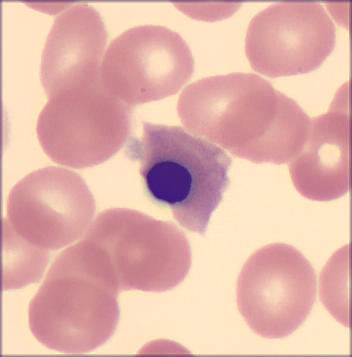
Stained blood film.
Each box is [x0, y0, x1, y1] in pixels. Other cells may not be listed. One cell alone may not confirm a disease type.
[139, 122, 230, 232]: erythroblast